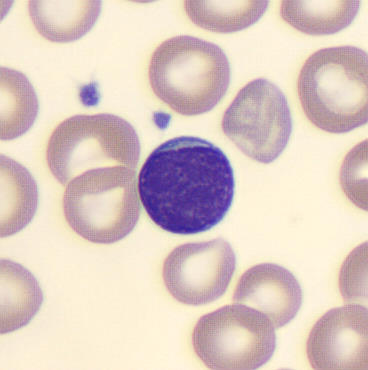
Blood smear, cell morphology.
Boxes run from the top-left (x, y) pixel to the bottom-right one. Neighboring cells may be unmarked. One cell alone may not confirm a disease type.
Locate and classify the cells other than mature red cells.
Lymphocyte: (137, 132) to (239, 237)